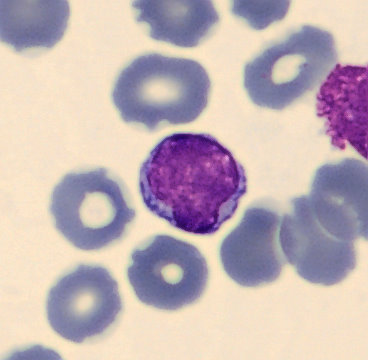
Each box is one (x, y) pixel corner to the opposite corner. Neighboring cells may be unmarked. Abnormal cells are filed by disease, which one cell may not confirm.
Peripheral blood smear.
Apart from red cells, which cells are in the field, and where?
Chronic lymphocytic leukemia cell: (137, 129) to (246, 236)
Chronic lymphocytic leukemia cell: (316, 60) to (367, 165)